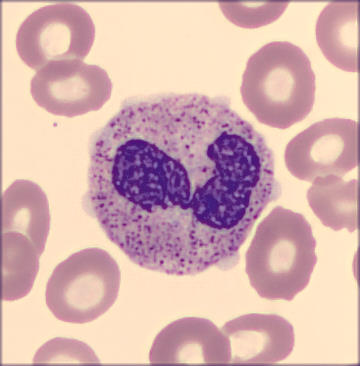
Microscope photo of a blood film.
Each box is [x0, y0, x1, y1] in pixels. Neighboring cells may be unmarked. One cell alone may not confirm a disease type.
Neutrophil: [83, 88, 270, 280]